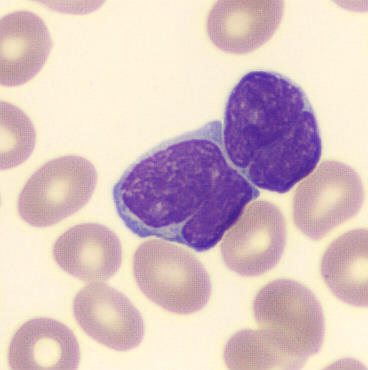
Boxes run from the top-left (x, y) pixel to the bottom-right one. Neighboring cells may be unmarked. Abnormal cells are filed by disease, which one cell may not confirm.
Blood smear, cell morphology.
Mantle cell lymphoma cell: (109, 120) to (258, 253)
Mantle cell lymphoma cell: (222, 66) to (322, 194)